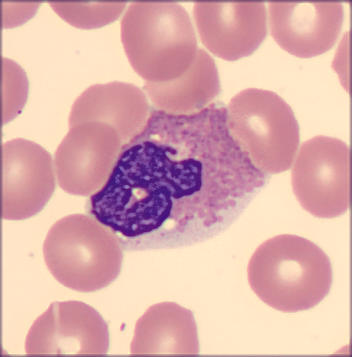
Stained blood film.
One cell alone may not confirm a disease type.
This is an eosinophil.